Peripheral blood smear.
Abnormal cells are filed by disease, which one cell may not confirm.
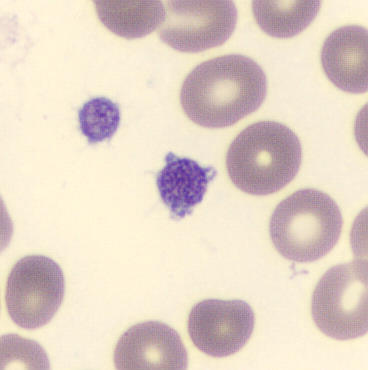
Giant platelet.